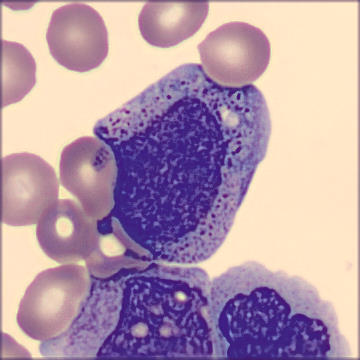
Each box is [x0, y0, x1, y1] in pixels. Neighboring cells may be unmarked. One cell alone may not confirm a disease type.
Microscope photo of a blood film.
Acute promyelocytic leukemia (AML-M3) cell: [77, 272, 193, 360]
Acute promyelocytic leukemia (AML-M3) cell: [93, 64, 269, 264]